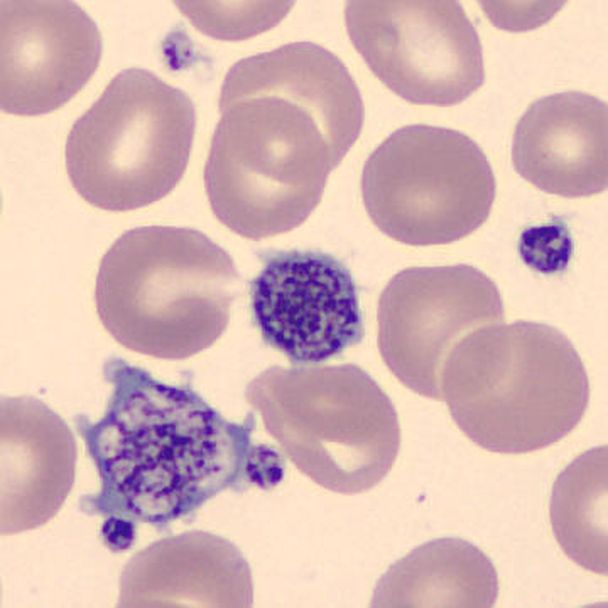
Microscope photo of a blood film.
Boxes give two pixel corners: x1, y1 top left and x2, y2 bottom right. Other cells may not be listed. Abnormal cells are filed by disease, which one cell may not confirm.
Giant platelet: x1=84 y1=359 x2=245 y2=529